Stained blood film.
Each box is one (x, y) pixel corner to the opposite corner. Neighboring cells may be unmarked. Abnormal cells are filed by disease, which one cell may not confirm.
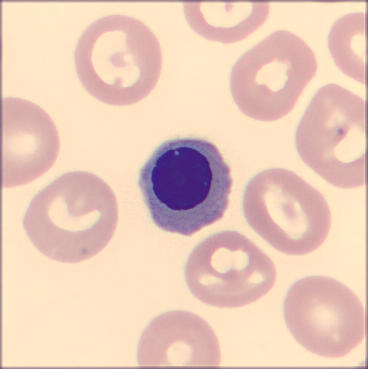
Erythroblast: (138, 134) to (231, 235)